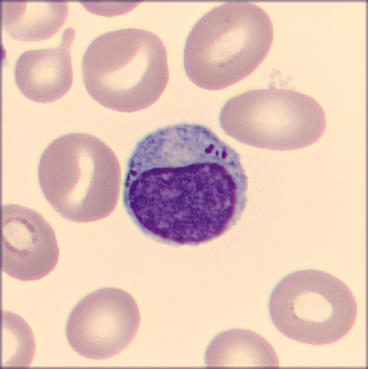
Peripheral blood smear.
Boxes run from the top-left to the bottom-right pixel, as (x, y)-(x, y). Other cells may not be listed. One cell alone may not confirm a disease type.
Large granular lymphocyte: (121, 121)-(248, 247)